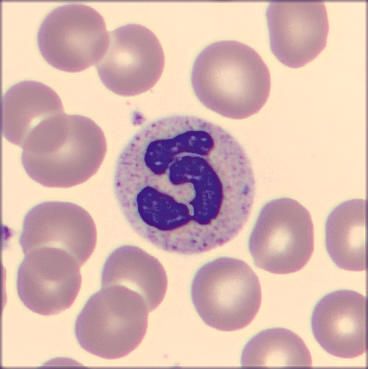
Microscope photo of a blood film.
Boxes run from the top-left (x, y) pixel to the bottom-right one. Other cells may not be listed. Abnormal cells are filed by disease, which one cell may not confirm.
(112, 114) to (256, 258): neutrophil